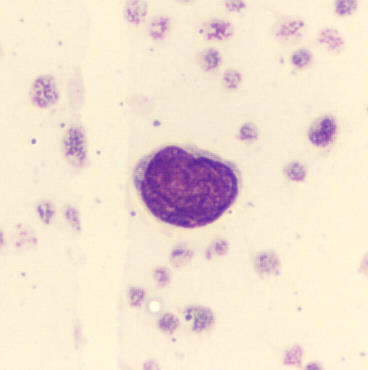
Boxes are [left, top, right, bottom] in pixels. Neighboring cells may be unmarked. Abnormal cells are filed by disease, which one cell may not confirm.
Blood smear, cell morphology.
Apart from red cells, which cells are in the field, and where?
Sézary cell: [132, 141, 242, 231]